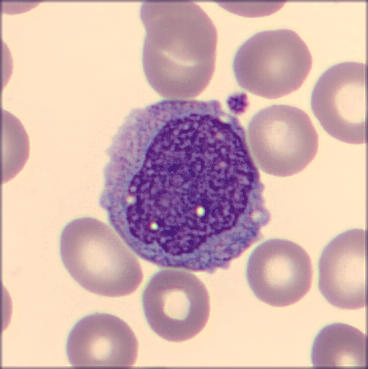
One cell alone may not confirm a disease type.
Blood smear, cell morphology.
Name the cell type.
The cell is a monocyte.